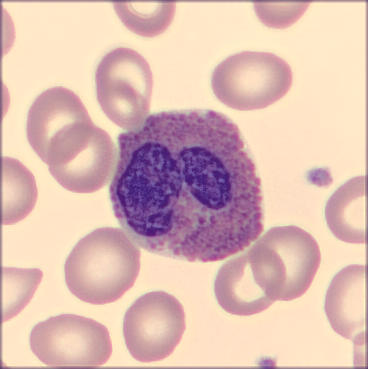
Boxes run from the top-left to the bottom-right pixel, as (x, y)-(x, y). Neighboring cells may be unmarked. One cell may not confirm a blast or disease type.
Stained blood film.
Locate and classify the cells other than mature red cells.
Eosinophil: (107, 108)-(264, 263)